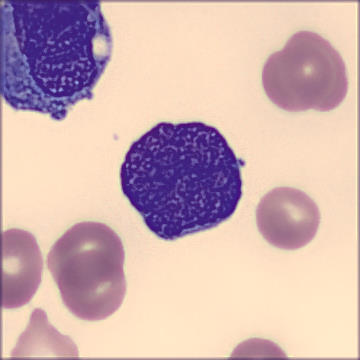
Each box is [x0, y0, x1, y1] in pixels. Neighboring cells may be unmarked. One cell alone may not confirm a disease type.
Microscope photo of a blood film.
Undifferentiated blast: [8, 10, 96, 102]
Undifferentiated blast: [119, 118, 245, 241]